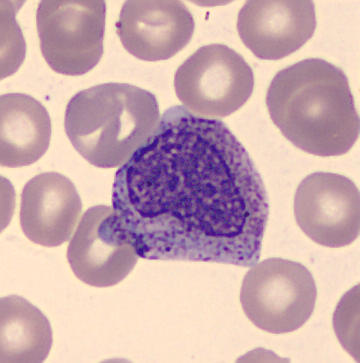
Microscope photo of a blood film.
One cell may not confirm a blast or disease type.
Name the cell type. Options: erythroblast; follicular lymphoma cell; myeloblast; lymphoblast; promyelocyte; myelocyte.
The cell is a myelocyte.